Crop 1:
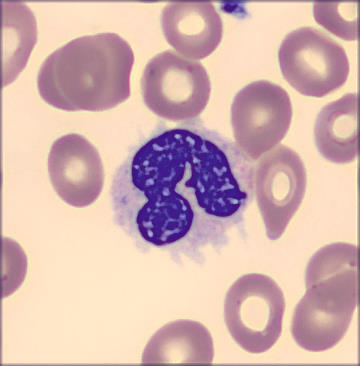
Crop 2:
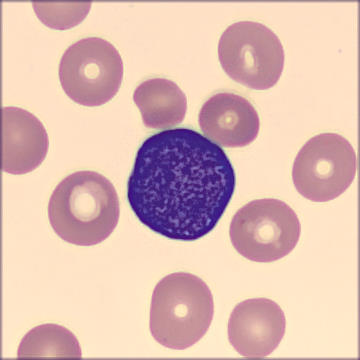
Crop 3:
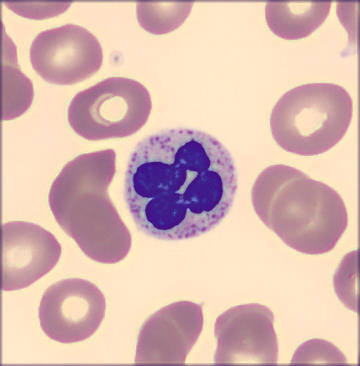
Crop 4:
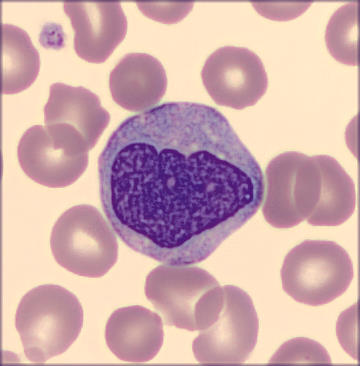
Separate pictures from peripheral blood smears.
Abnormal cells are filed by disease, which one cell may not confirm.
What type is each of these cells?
Crop 1: neutrophil
Crop 2: lymphoblast
Crop 3: neutrophil
Crop 4: monocyte